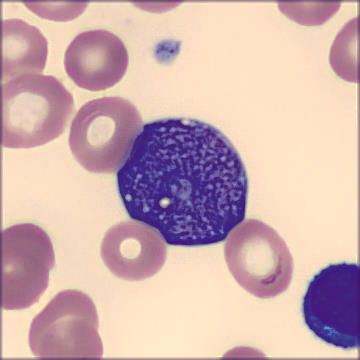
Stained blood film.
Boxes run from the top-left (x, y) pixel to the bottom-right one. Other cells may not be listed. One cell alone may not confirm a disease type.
(115, 114) to (252, 249): undifferentiated blast